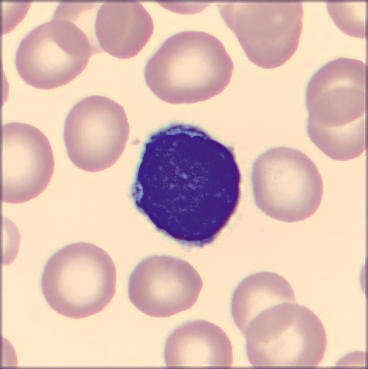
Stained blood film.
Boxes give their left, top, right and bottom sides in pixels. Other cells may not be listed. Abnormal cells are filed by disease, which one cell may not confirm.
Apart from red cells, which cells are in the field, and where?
Sézary cell: left=129, top=119, right=242, bottom=247